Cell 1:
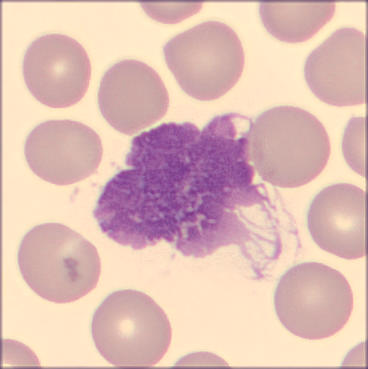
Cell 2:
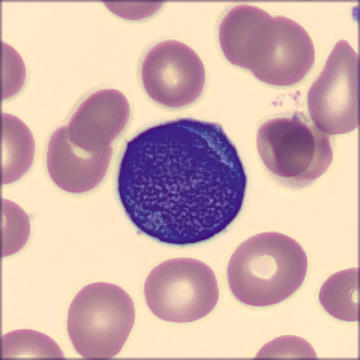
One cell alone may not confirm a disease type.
Stained blood films; one typed cell per picture, not always from one patient.
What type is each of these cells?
Cell 1: lysed cell
Cell 2: acute promyelocytic leukemia (AML-M3) cell